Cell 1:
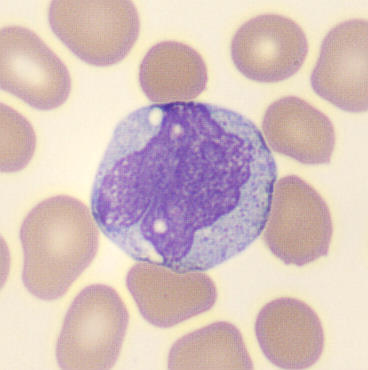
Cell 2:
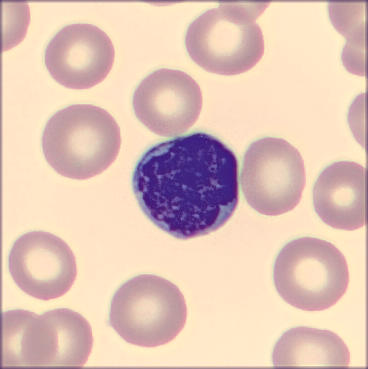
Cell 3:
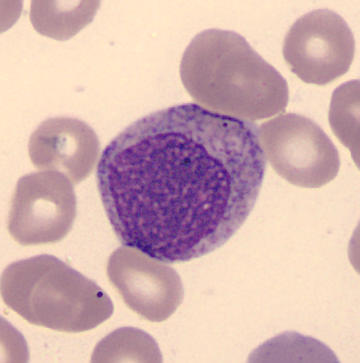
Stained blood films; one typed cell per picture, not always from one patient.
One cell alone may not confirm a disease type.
Cell 1: monocyte
Cell 2: chronic lymphocytic leukemia cell
Cell 3: myelocyte